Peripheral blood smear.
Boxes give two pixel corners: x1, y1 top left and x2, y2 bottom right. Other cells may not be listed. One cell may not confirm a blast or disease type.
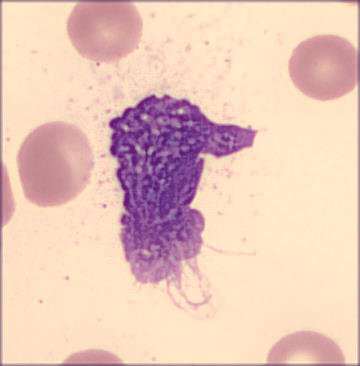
x1=98 y1=92 x2=208 y2=287: lysed cell